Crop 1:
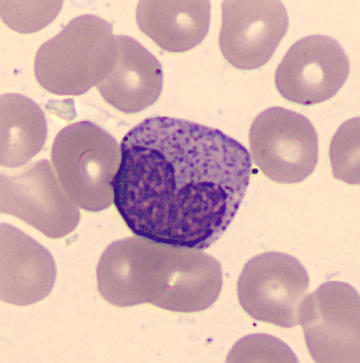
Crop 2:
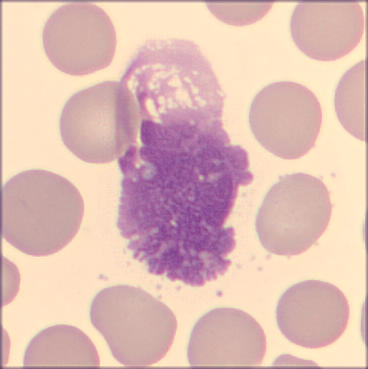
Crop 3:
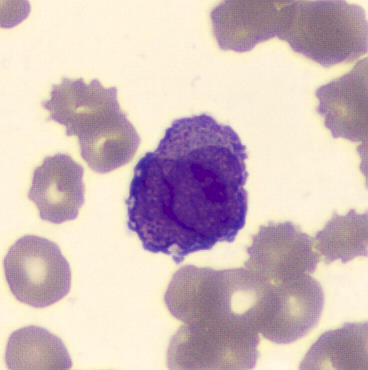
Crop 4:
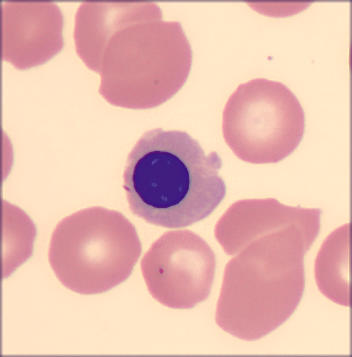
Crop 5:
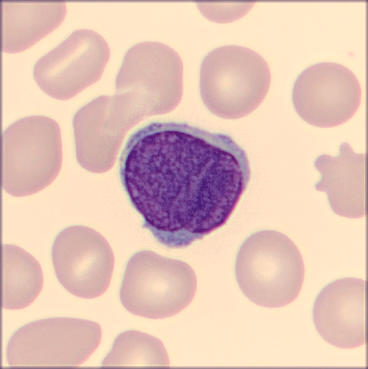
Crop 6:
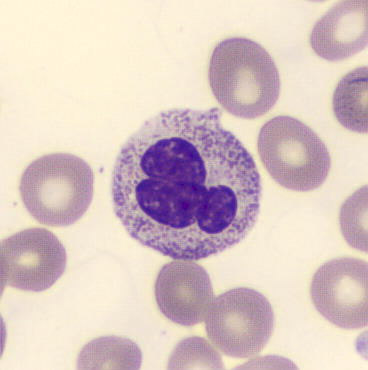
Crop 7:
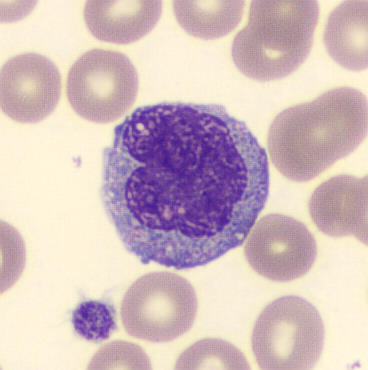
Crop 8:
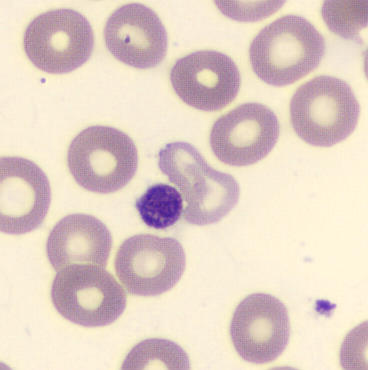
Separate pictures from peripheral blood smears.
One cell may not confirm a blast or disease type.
Crop 1: metamyelocyte
Crop 2: lysed cell
Crop 3: acute promyelocytic leukemia (AML-M3) cell
Crop 4: erythroblast
Crop 5: Sézary cell
Crop 6: neutrophil
Crop 7: monocyte
Crop 8: giant platelet